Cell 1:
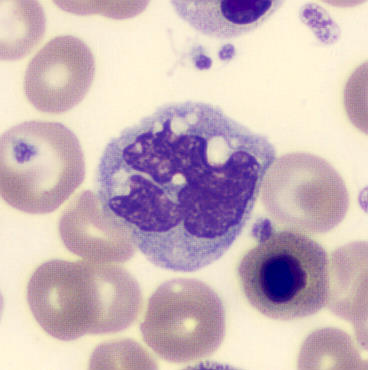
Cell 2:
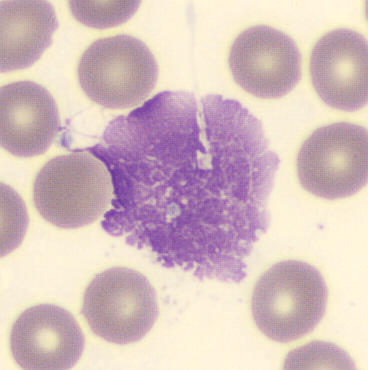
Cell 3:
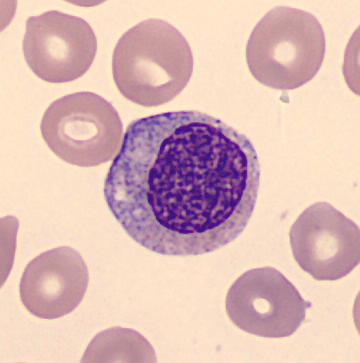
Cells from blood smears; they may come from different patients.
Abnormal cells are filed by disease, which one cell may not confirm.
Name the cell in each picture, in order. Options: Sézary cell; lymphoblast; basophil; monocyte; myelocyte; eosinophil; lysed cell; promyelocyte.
Cell 1: monocyte
Cell 2: lysed cell
Cell 3: myelocyte